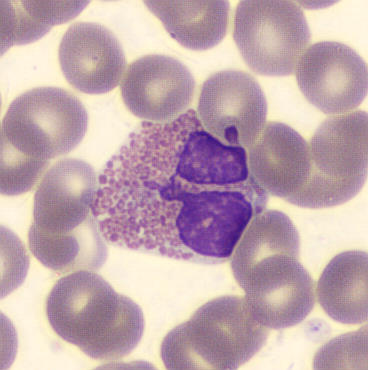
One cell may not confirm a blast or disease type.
Microscope photo of a blood film.
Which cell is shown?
Eosinophil.